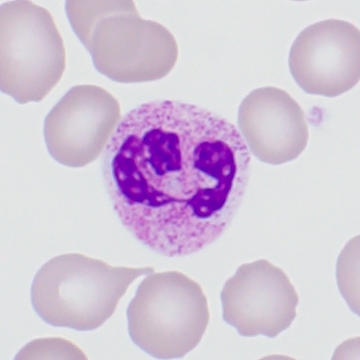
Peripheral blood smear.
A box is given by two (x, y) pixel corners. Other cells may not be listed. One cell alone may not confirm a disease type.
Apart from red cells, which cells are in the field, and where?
Neutrophil: (99, 94)-(254, 259)